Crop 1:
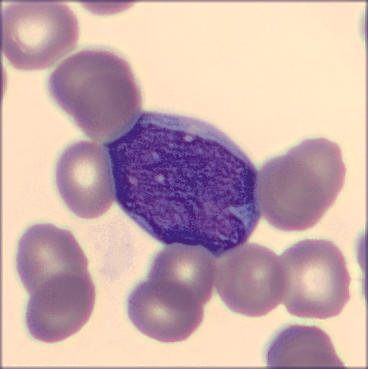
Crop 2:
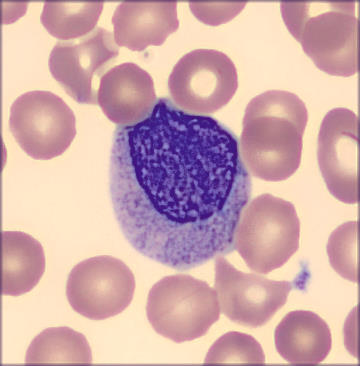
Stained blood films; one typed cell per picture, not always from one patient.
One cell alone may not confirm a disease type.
Crop 1: lymphoblast
Crop 2: myelocyte